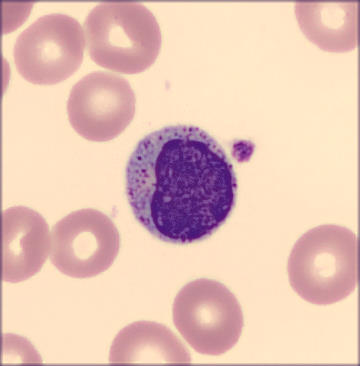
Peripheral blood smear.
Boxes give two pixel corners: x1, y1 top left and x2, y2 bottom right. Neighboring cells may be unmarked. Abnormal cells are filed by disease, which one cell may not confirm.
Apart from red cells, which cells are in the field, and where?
Large granular lymphocyte: x1=123 y1=122 x2=237 y2=245